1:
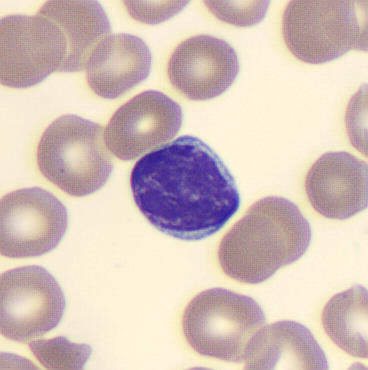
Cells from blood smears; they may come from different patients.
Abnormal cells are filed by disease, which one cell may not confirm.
Chronic lymphocytic leukemia cell.
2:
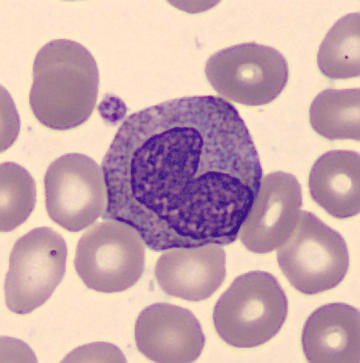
Metamyelocyte.
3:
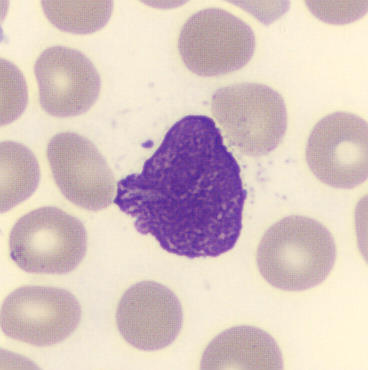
Lysed cell.
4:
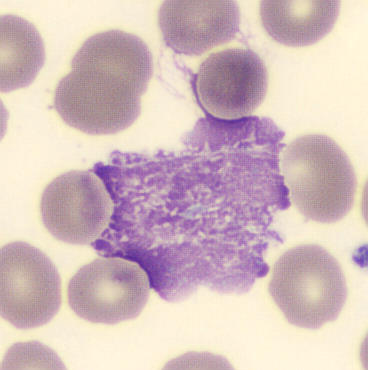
Lysed cell.